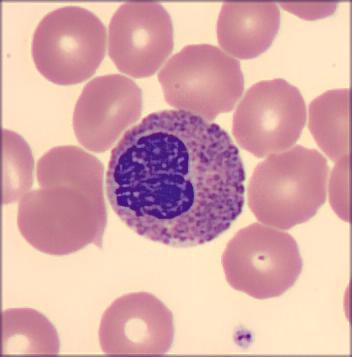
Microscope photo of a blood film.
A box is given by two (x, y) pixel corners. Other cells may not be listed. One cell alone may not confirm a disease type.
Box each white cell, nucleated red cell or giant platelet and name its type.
Eosinophil: (103, 108)-(245, 250)